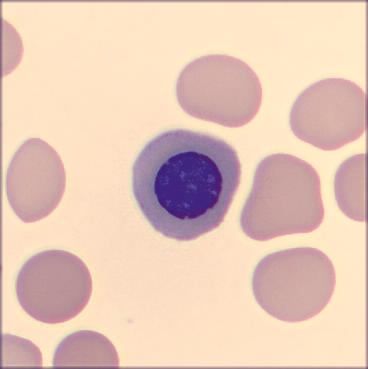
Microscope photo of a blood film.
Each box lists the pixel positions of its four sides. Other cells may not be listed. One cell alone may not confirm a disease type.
Erythroblast: left=131, top=126, right=241, bottom=241